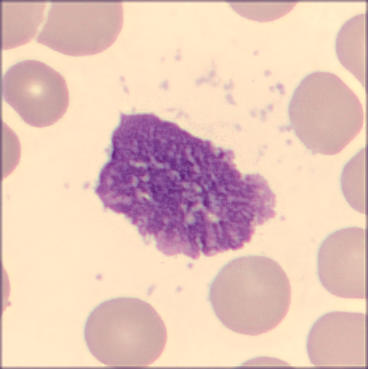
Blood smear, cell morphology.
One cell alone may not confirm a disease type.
Lysed cell.